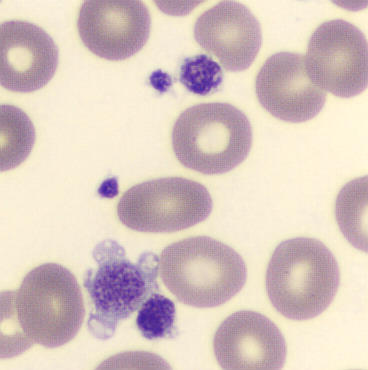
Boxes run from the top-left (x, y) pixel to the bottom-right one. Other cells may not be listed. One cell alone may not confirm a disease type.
Blood smear, cell morphology.
Giant platelet: (174, 29) to (239, 130)